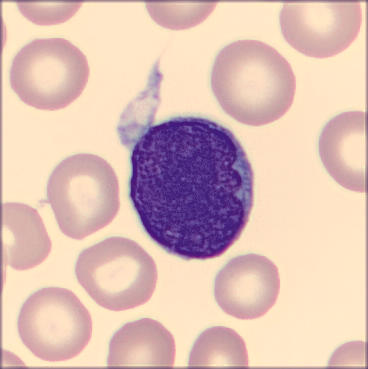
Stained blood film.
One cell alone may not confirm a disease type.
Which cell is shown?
This is a Sézary cell.